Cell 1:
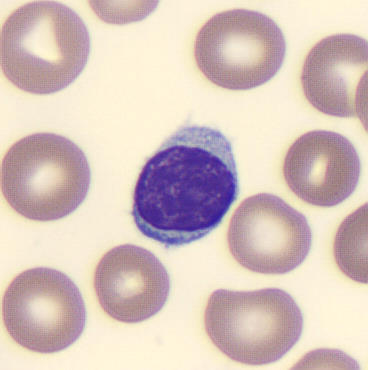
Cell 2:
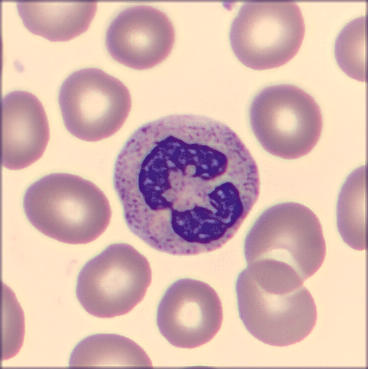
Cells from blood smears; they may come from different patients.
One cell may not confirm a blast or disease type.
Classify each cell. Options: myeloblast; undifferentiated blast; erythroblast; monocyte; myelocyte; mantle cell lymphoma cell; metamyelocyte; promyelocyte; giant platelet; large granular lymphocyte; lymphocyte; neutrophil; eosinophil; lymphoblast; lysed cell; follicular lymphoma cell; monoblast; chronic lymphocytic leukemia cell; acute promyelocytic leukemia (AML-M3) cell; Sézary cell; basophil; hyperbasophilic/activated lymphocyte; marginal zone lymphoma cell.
Cell 1: chronic lymphocytic leukemia cell
Cell 2: neutrophil